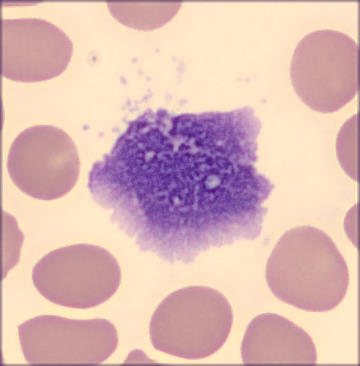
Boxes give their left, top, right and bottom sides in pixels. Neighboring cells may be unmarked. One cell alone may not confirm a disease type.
Microscope photo of a blood film.
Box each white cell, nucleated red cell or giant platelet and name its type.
Lysed cell: left=86, top=105, right=270, bottom=265